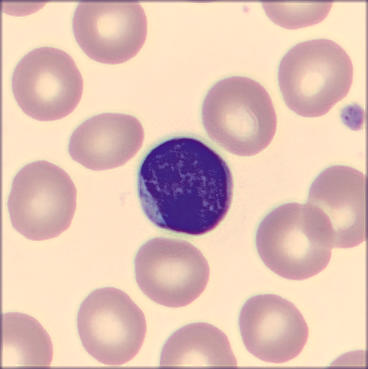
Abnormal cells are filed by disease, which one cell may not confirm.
Stained blood film.
Chronic lymphocytic leukemia cell.